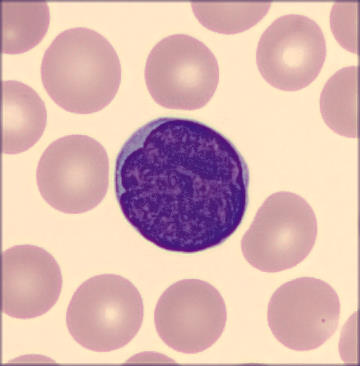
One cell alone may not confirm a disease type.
Microscope photo of a blood film.
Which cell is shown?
Sézary cell.